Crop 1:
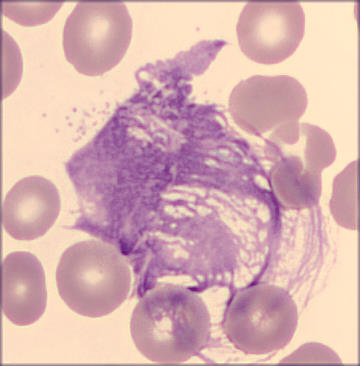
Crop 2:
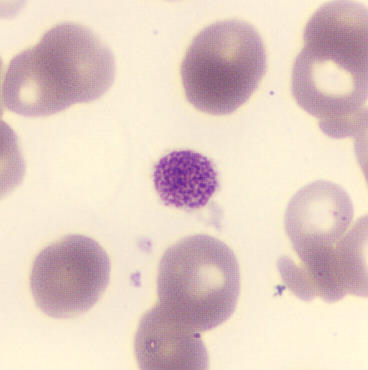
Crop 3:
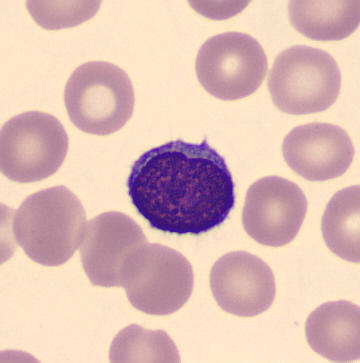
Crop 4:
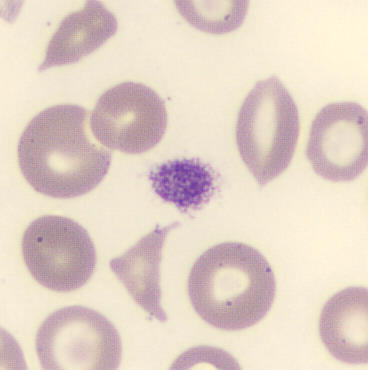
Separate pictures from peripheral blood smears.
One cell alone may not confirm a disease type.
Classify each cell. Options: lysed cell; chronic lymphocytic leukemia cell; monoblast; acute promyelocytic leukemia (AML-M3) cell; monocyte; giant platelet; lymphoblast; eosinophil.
Crop 1: lysed cell
Crop 2: giant platelet
Crop 3: chronic lymphocytic leukemia cell
Crop 4: giant platelet